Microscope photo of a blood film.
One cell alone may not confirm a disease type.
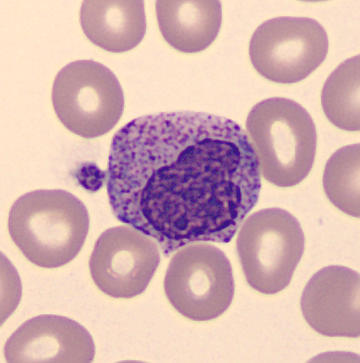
This is a metamyelocyte.